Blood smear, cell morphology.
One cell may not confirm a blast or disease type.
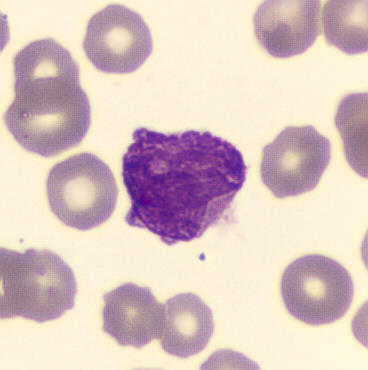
Cell type: acute promyelocytic leukemia (AML-M3) cell.